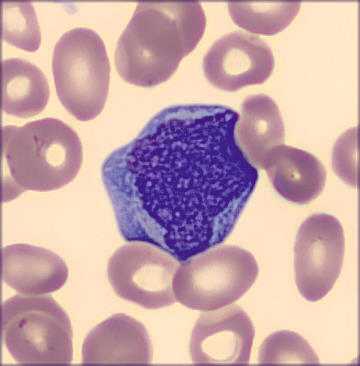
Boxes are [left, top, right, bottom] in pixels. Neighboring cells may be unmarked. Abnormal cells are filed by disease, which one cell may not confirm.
Microscope photo of a blood film.
Undifferentiated blast: [99, 99, 257, 262]